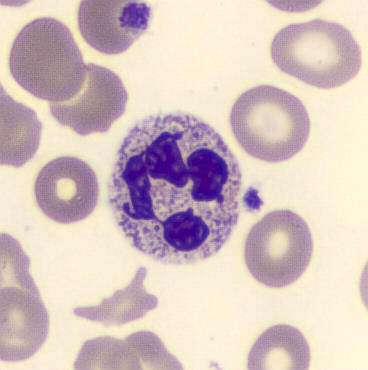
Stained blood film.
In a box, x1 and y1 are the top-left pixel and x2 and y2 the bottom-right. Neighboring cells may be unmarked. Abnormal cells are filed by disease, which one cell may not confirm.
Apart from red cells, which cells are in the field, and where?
Neutrophil: x1=106 y1=108 x2=245 y2=268